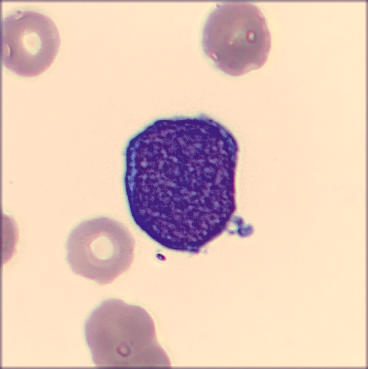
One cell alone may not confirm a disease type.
Blood smear, cell morphology.
Cell type: lymphoblast.